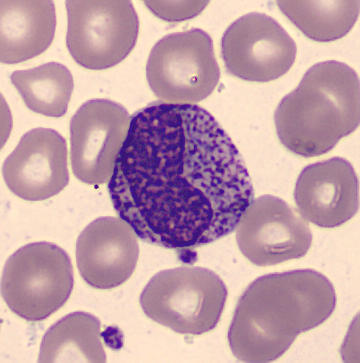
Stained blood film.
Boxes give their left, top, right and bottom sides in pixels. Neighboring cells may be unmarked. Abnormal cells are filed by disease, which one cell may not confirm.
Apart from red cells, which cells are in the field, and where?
Metamyelocyte: left=105, top=99, right=253, bottom=249